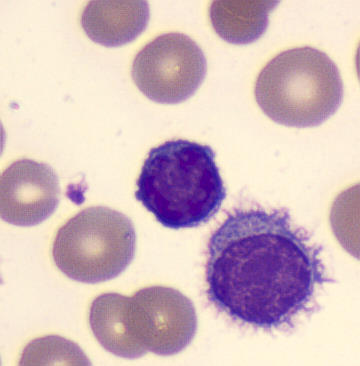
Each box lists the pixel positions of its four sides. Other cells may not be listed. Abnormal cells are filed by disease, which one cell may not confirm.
Blood smear, cell morphology.
Lymphocyte: left=133, top=136, right=228, bottom=230
Lymphocyte: left=200, top=194, right=326, bottom=337